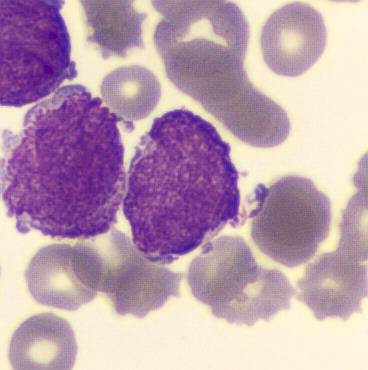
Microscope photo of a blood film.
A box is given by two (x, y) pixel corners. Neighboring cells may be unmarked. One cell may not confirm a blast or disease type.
(0, 82)-(129, 240): acute promyelocytic leukemia (AML-M3) cell
(123, 107)-(241, 263): acute promyelocytic leukemia (AML-M3) cell